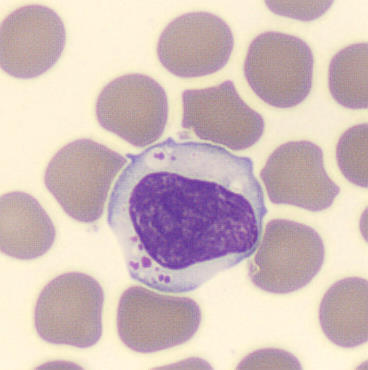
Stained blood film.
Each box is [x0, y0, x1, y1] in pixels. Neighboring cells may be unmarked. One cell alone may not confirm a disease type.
[105, 133, 267, 295]: large granular lymphocyte